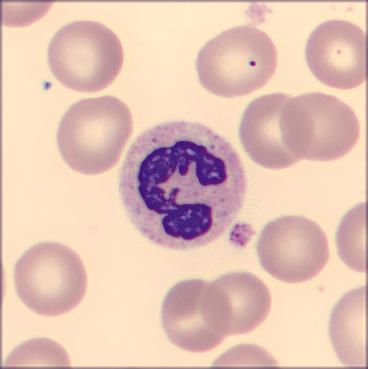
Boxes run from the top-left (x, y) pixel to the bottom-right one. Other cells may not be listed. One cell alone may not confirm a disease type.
Blood smear, cell morphology.
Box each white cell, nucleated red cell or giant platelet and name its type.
Neutrophil: (117, 118) to (247, 251)